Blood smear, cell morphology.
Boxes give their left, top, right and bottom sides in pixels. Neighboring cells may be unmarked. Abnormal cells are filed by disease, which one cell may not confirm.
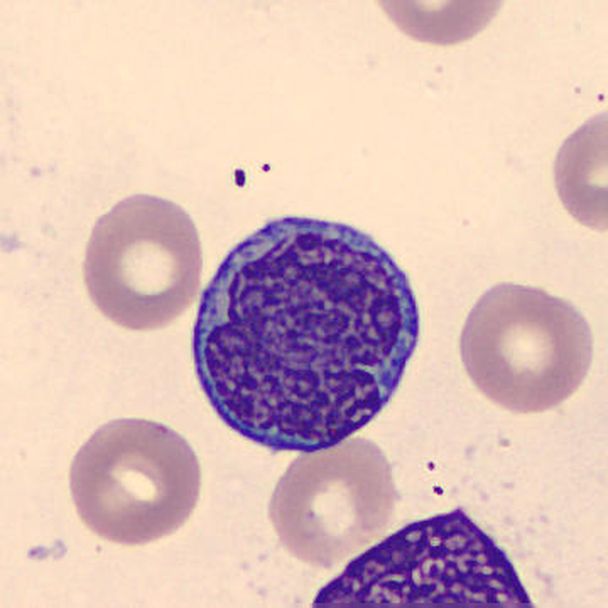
left=189, top=209, right=423, bottom=457: monoblast